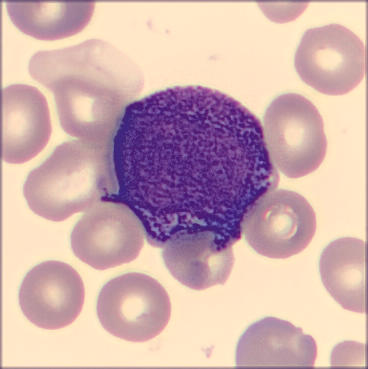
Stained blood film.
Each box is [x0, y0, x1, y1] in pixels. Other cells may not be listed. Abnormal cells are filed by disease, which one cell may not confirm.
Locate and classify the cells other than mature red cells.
Promyelocyte: [105, 82, 274, 277]